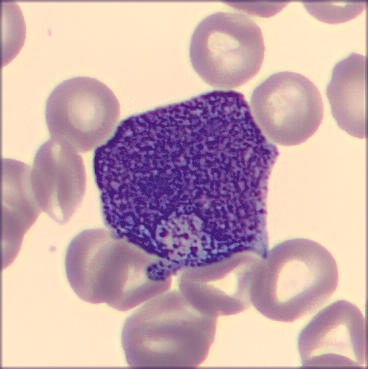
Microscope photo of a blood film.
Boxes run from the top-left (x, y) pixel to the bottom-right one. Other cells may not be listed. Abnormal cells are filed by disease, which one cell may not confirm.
Promyelocyte: (90, 88) to (279, 276)